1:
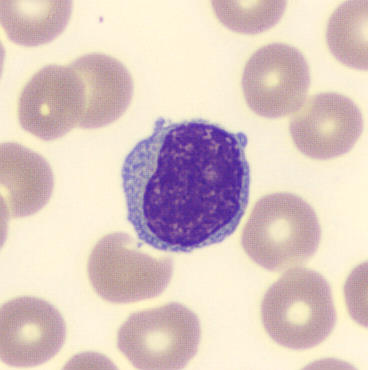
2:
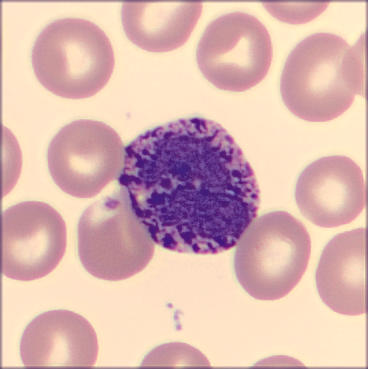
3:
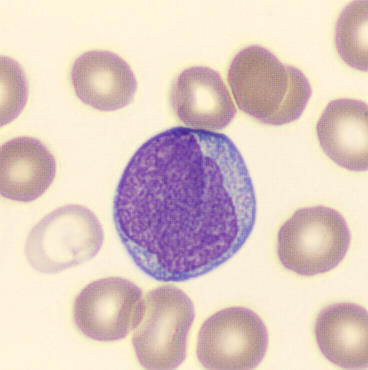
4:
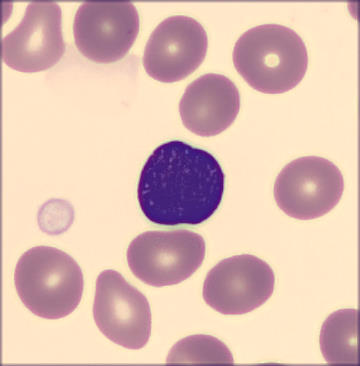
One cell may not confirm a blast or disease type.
Separate pictures from peripheral blood smears.
1: marginal zone lymphoma cell
2: basophil
3: monoblast
4: follicular lymphoma cell